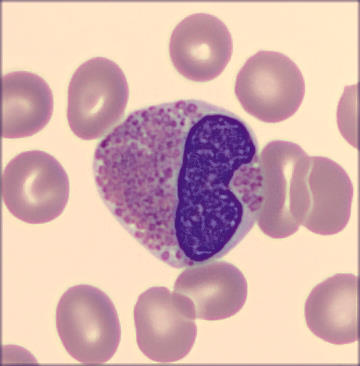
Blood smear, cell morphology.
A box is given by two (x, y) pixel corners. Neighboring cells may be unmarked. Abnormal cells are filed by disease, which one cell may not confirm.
Eosinophil: (92, 95)-(262, 271)